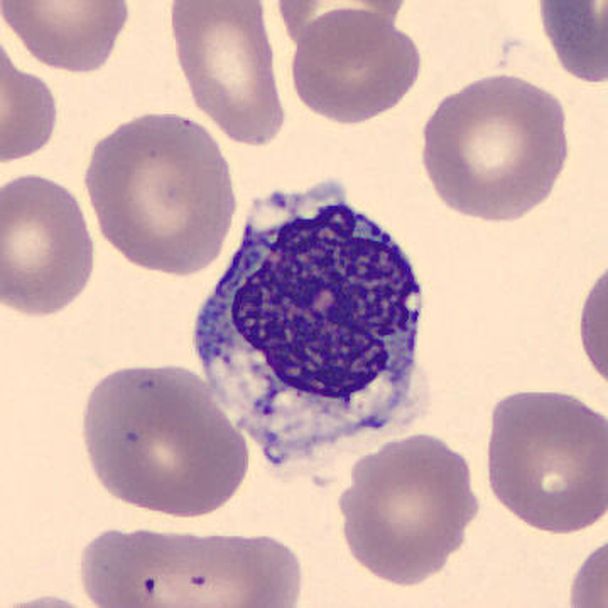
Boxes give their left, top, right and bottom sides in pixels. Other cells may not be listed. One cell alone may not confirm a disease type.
Stained blood film.
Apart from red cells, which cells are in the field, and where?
Monocyte: left=193, top=179, right=429, bottom=479